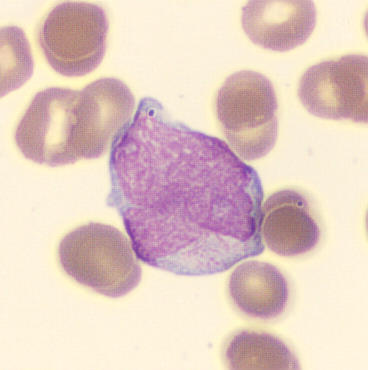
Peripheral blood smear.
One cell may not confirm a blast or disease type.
Acute promyelocytic leukemia (AML-M3) cell.